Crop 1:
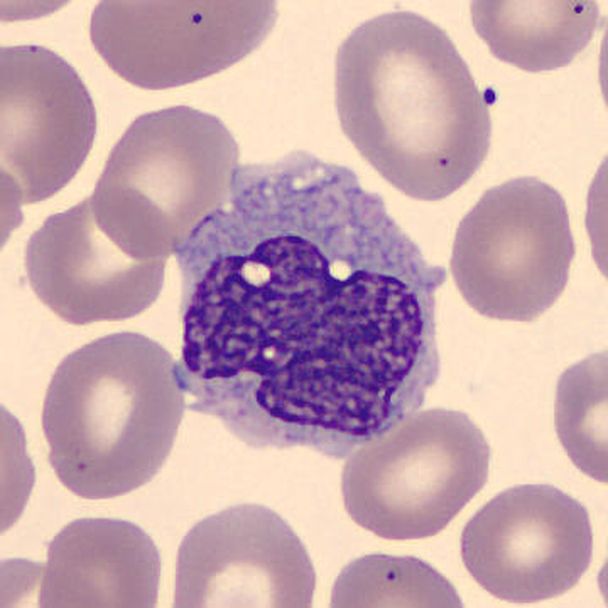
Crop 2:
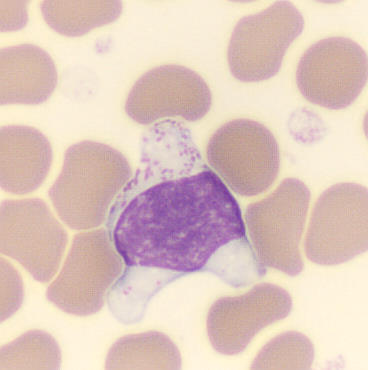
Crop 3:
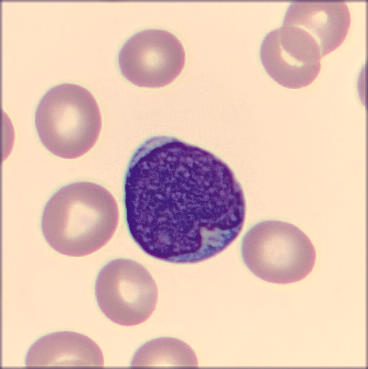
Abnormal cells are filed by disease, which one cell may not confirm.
Separate pictures from peripheral blood smears.
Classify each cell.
Crop 1: monocyte
Crop 2: large granular lymphocyte
Crop 3: lymphoblast